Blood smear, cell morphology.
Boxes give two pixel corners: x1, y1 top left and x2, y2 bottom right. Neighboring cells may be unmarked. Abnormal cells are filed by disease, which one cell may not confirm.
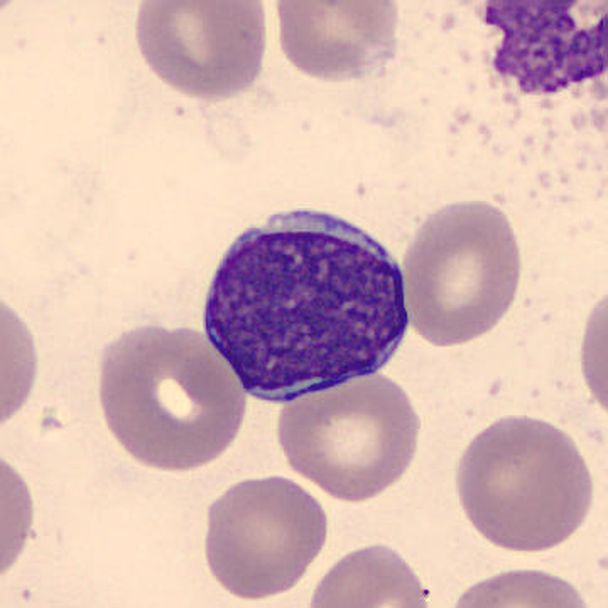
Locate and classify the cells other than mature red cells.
Marginal zone lymphoma cell: x1=202 y1=205 x2=410 y2=403